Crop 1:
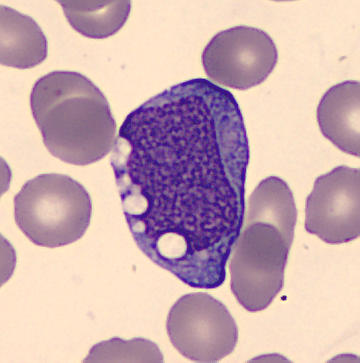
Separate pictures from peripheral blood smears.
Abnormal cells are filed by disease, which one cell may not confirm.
Myeloblast.
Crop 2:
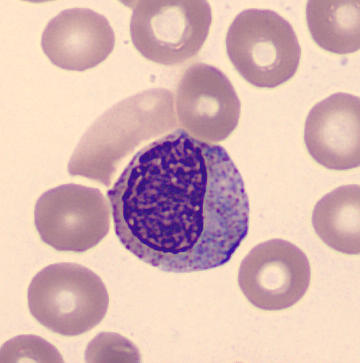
Myelocyte.
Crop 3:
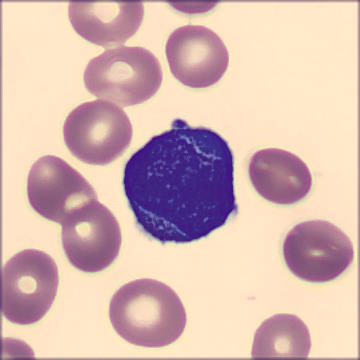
Acute promyelocytic leukemia (AML-M3) cell.